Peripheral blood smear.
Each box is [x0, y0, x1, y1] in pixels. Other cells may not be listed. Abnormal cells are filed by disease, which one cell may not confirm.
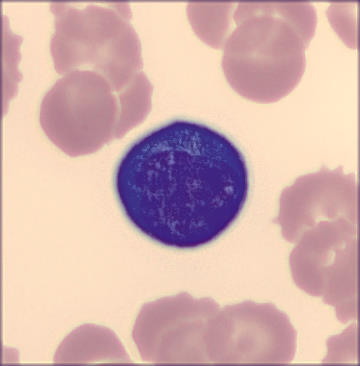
Hyperbasophilic/activated lymphocyte: [112, 116, 251, 252]